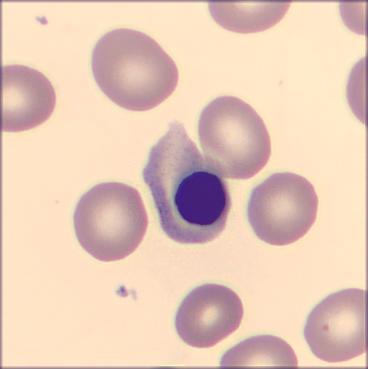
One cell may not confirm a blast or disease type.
Microscope photo of a blood film.
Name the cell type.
This is an erythroblast.